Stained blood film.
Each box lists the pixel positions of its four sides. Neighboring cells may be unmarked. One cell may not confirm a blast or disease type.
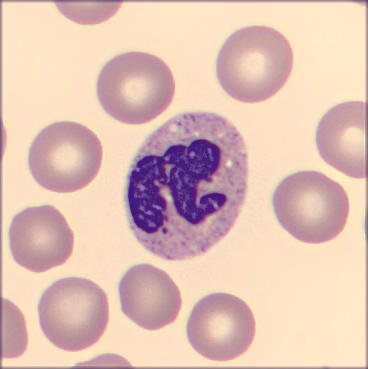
left=122, top=110, right=249, bottom=261: neutrophil